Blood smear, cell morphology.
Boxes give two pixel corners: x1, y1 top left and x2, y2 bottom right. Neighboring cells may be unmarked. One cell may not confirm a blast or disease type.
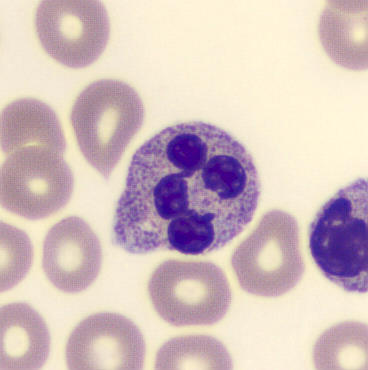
Neutrophil: x1=110 y1=118 x2=264 y2=260